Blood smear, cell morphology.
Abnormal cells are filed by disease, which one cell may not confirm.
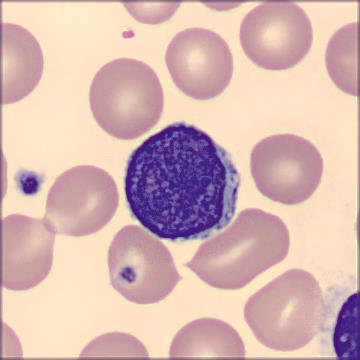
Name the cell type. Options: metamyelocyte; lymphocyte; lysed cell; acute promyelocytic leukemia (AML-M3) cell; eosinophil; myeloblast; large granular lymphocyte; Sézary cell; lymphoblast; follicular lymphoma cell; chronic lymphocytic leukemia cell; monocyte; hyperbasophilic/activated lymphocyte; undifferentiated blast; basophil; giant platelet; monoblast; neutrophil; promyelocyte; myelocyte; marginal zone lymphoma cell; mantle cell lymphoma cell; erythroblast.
The cell is a Sézary cell.